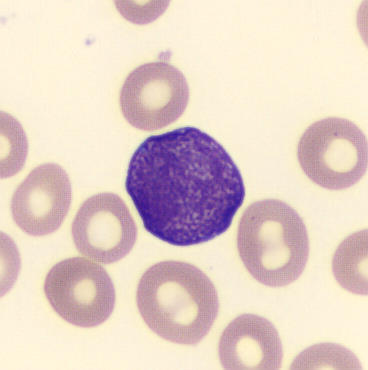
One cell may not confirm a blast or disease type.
Stained blood film.
Cell type: mantle cell lymphoma cell.